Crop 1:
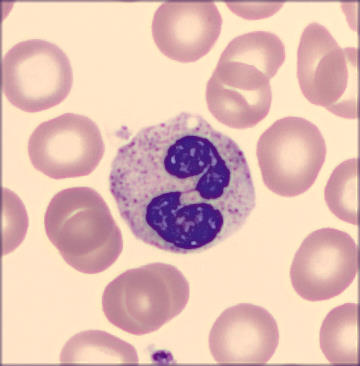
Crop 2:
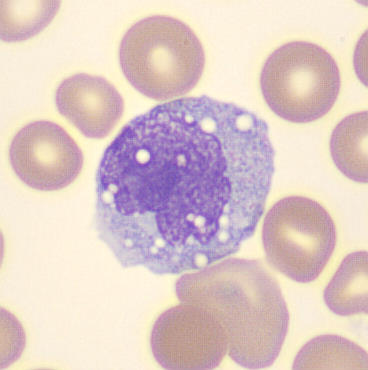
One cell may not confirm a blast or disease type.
Cells from blood smears; they may come from different patients.
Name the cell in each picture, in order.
Crop 1: neutrophil
Crop 2: monocyte